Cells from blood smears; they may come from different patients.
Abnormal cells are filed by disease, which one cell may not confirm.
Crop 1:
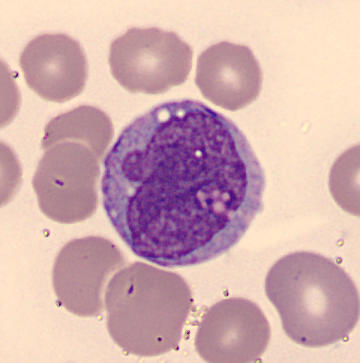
Monoblast.
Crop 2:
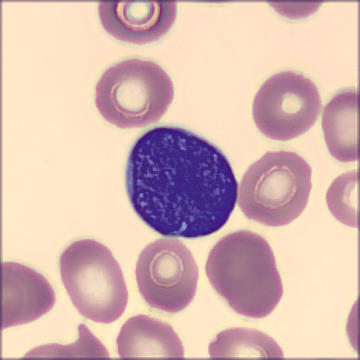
Undifferentiated blast.